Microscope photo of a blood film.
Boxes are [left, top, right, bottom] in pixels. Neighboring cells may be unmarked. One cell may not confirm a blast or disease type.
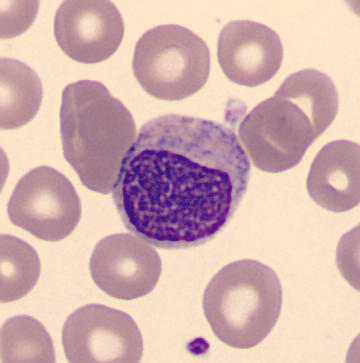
Myelocyte: [113, 112, 251, 251]